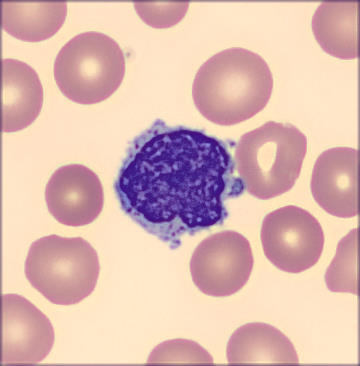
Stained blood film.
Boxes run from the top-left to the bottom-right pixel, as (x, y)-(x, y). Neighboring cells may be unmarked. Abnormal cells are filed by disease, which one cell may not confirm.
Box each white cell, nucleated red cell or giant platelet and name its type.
Lymphocyte: (111, 118)-(237, 248)